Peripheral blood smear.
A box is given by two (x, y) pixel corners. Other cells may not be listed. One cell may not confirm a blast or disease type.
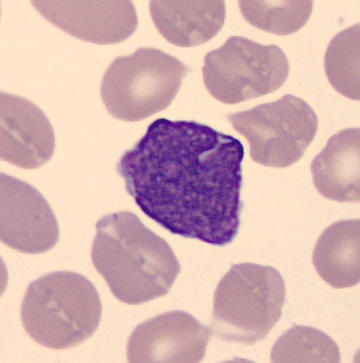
(117, 115)-(247, 245): follicular lymphoma cell